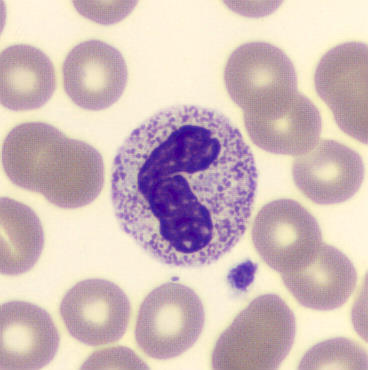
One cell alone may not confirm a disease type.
Peripheral blood smear.
Neutrophil.